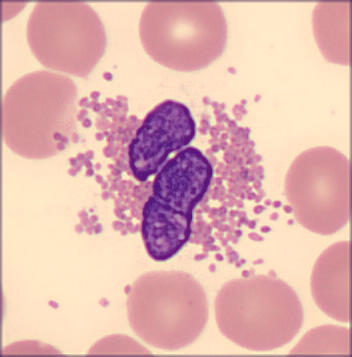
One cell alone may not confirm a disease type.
Microscope photo of a blood film.
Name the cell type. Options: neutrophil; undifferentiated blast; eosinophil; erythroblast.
This is an eosinophil.